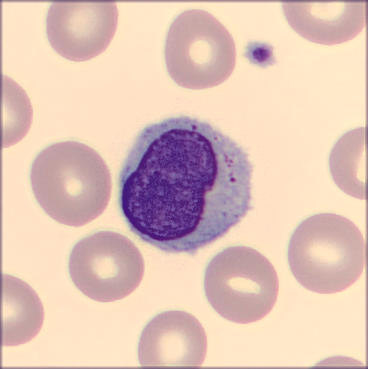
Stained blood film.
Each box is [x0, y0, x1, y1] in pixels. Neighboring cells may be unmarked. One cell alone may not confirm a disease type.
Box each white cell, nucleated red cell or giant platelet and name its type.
Large granular lymphocyte: [115, 115, 252, 257]